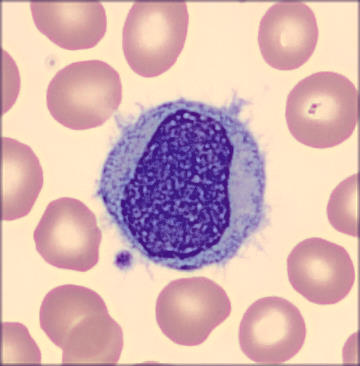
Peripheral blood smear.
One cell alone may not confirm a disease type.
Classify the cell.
The cell is a marginal zone lymphoma cell.